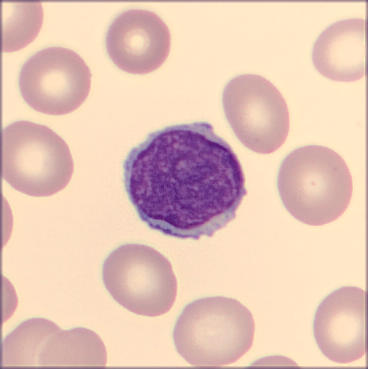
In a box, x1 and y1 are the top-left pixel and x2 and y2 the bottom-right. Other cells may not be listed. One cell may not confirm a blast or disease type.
Blood smear, cell morphology.
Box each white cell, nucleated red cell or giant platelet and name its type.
Marginal zone lymphoma cell: x1=123 y1=119 x2=245 y2=241